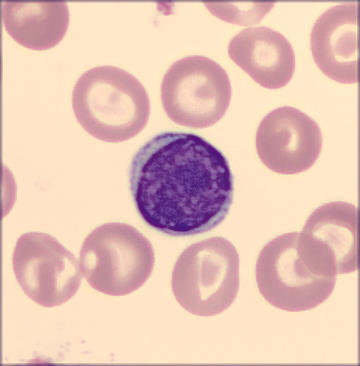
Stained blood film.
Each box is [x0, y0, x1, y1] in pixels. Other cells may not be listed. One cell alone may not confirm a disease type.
[127, 130, 236, 237]: chronic lymphocytic leukemia cell